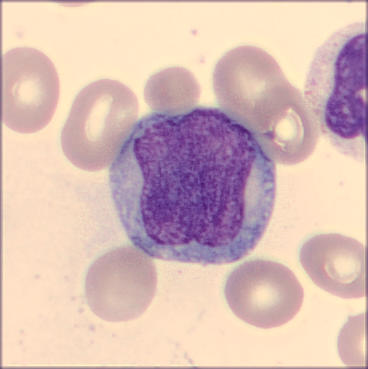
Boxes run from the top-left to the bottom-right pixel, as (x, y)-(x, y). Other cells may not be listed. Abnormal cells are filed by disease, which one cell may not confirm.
Peripheral blood smear.
Monoblast: (108, 104)-(275, 265)